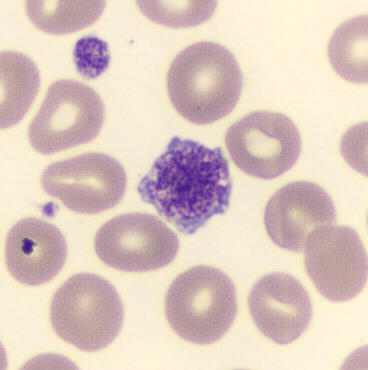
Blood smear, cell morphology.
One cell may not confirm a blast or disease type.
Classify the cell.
Giant platelet.